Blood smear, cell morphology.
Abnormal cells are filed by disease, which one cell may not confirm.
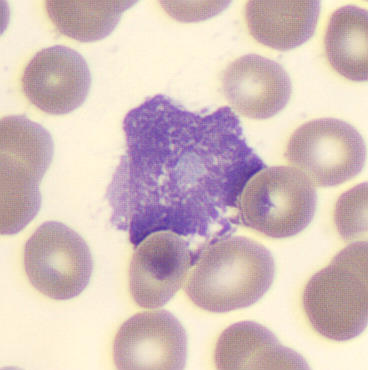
Lysed cell.